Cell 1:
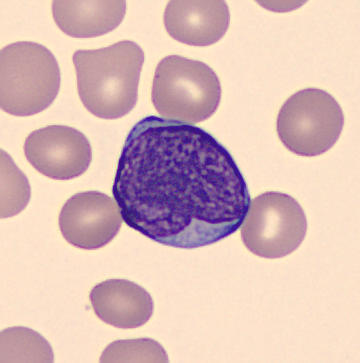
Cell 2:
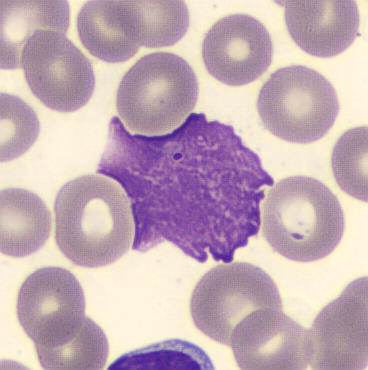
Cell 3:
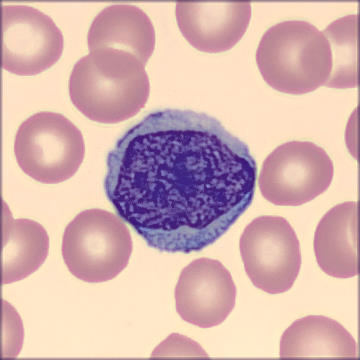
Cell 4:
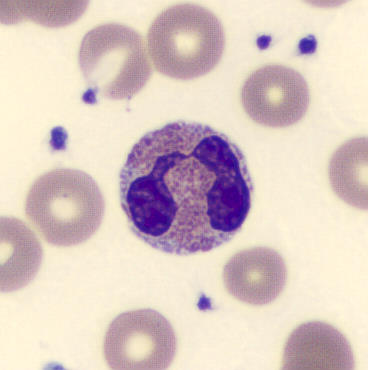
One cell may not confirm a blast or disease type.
Cells from blood smears; they may come from different patients.
Cell 1: lymphoblast
Cell 2: lysed cell
Cell 3: chronic lymphocytic leukemia cell
Cell 4: eosinophil